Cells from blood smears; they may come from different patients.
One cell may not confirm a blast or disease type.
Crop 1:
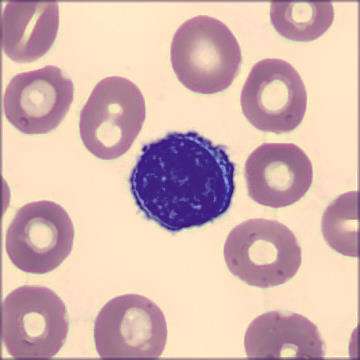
Lymphocyte.
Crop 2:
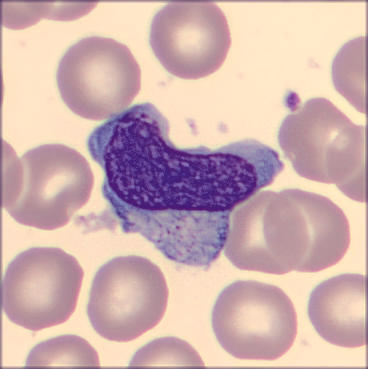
Hyperbasophilic/activated lymphocyte.
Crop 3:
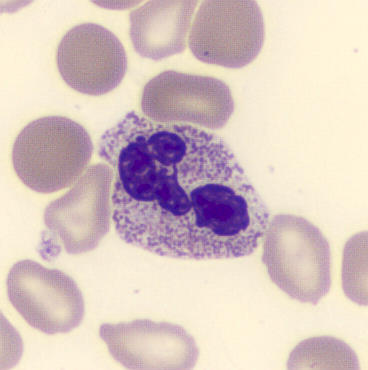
Neutrophil.
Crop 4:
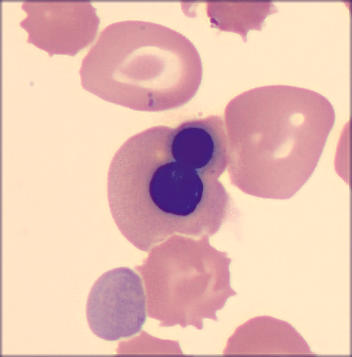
Erythroblast.